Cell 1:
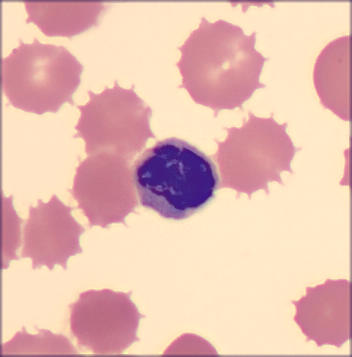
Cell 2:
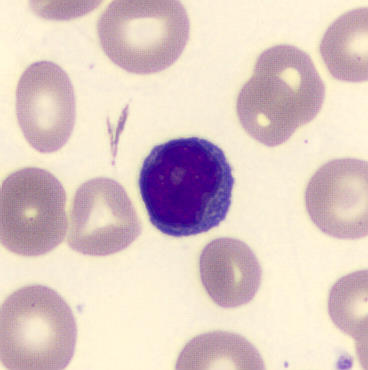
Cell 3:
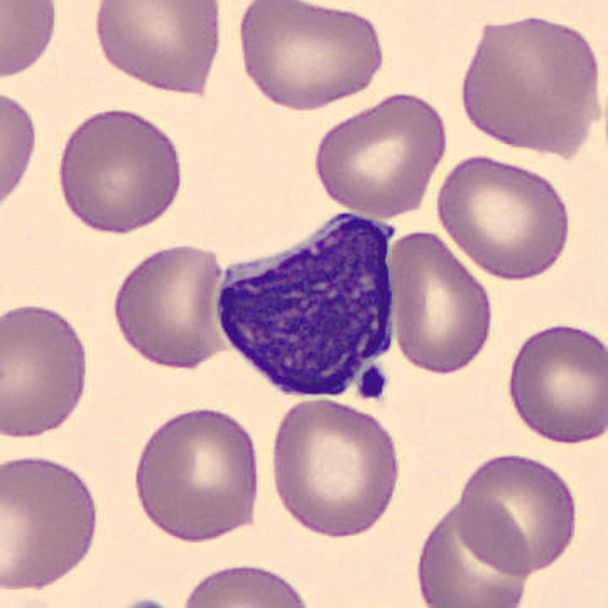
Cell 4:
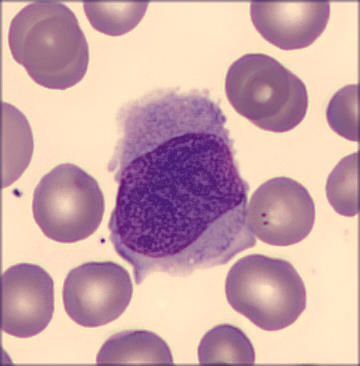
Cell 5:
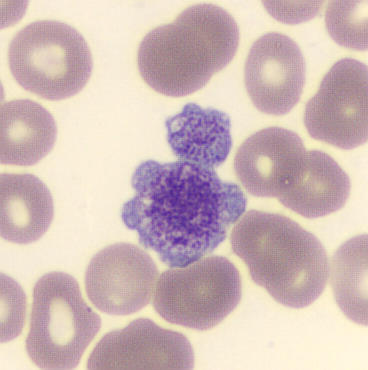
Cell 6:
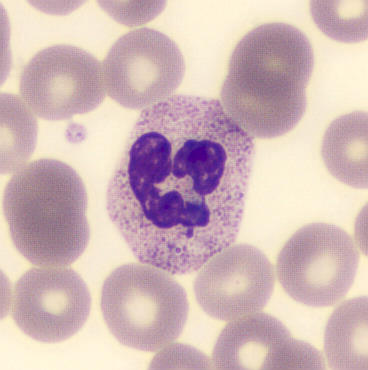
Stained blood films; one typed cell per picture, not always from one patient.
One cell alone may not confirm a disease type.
Cell 1: erythroblast
Cell 2: lymphocyte
Cell 3: chronic lymphocytic leukemia cell
Cell 4: acute promyelocytic leukemia (AML-M3) cell
Cell 5: giant platelet
Cell 6: neutrophil